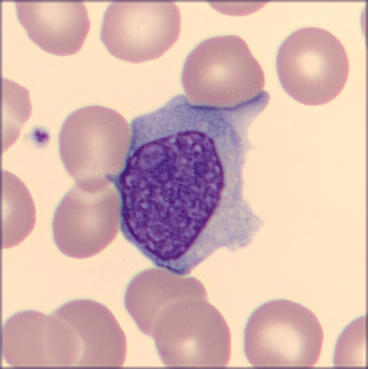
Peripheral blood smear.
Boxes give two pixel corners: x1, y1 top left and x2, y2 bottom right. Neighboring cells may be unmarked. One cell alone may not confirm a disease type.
Hyperbasophilic/activated lymphocyte: x1=113 y1=95 x2=260 y2=275